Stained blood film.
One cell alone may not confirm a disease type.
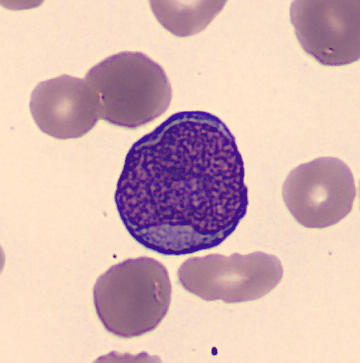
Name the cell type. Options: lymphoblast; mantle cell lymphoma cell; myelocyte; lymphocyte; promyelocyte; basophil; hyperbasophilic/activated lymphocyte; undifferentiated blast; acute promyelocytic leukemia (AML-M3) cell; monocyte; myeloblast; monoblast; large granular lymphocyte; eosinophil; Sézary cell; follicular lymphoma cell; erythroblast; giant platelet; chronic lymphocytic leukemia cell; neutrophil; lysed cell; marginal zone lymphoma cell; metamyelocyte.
The cell is a monoblast.